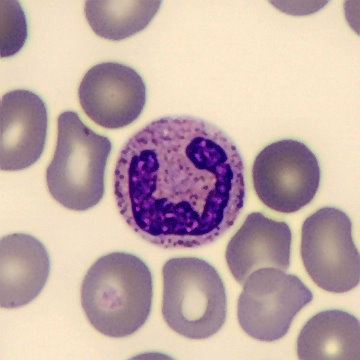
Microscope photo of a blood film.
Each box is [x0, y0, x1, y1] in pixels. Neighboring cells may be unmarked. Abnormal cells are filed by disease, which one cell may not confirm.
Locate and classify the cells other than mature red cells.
Neutrophil: [107, 114, 248, 252]